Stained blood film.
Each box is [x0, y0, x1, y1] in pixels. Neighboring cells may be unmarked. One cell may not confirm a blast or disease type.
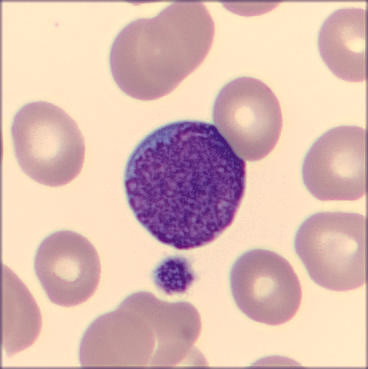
Lymphoblast: [121, 119, 247, 249]